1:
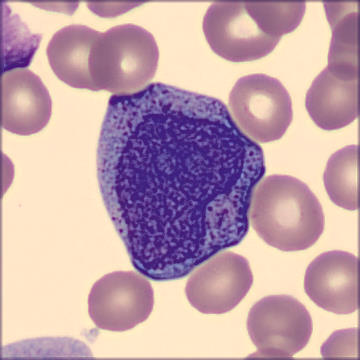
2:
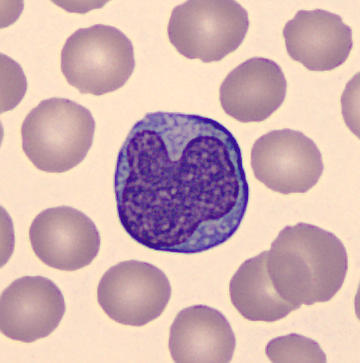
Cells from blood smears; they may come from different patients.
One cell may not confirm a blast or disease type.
1: acute promyelocytic leukemia (AML-M3) cell
2: hyperbasophilic/activated lymphocyte